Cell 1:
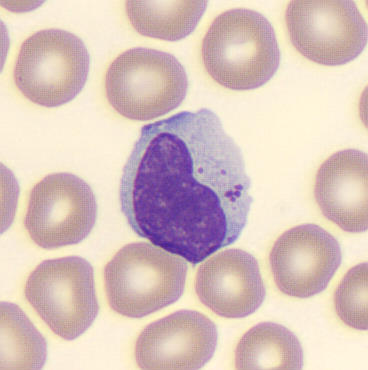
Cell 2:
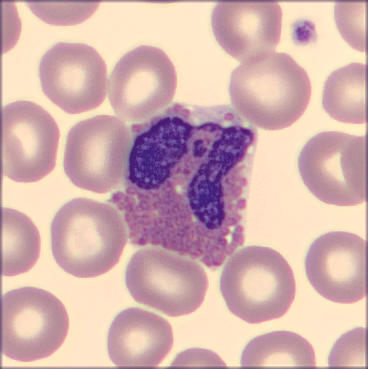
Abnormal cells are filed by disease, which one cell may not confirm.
Stained blood films; one typed cell per picture, not always from one patient.
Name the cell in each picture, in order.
Cell 1: large granular lymphocyte
Cell 2: eosinophil